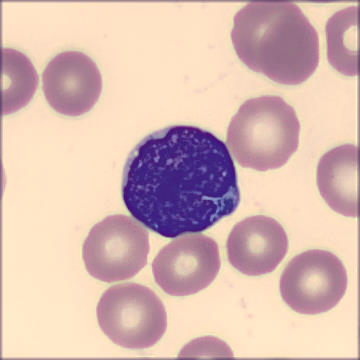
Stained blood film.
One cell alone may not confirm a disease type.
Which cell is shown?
The cell is an undifferentiated blast.